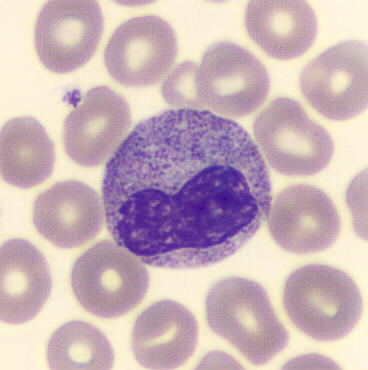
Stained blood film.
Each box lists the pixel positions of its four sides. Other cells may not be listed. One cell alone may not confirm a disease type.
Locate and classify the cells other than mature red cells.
Metamyelocyte: left=97, top=105, right=275, bottom=272